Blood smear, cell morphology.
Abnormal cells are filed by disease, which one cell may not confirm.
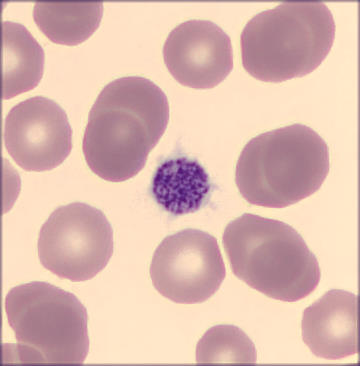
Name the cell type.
Giant platelet.